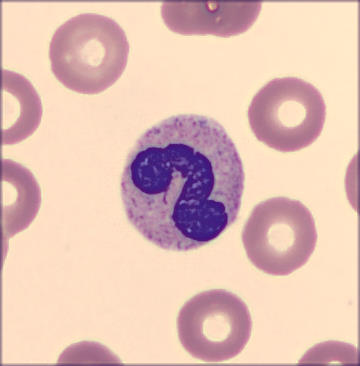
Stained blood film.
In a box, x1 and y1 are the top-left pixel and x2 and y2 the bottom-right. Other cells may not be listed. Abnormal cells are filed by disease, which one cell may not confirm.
Neutrophil: x1=119 y1=112 x2=246 y2=253